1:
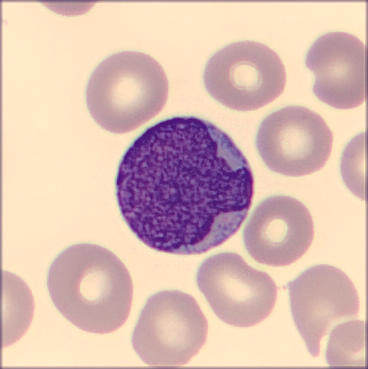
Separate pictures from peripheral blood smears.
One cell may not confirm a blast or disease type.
Myeloblast.
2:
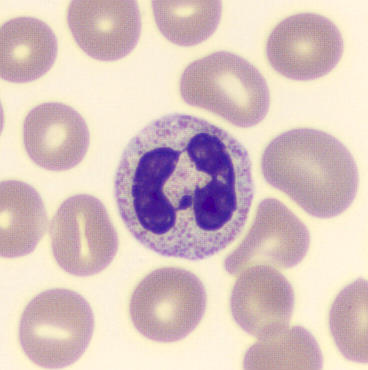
Neutrophil.
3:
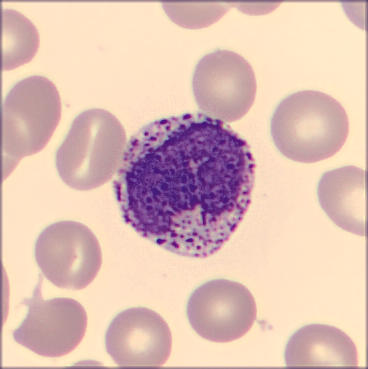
Basophil.
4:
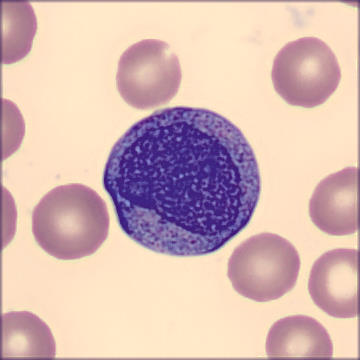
Acute promyelocytic leukemia (AML-M3) cell.
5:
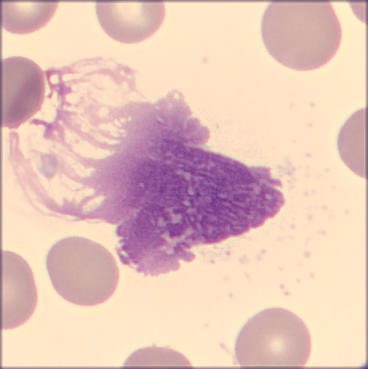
Lysed cell.
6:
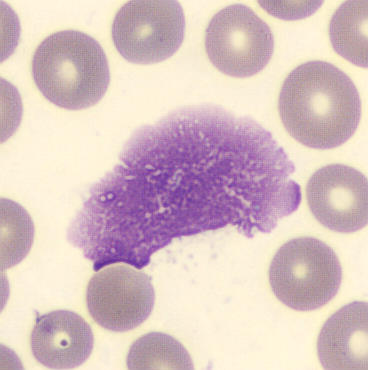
Lysed cell.